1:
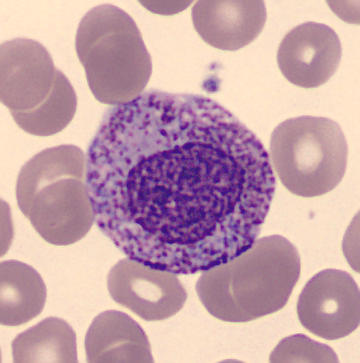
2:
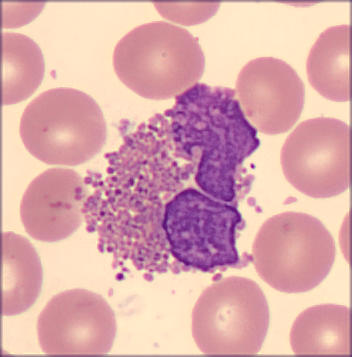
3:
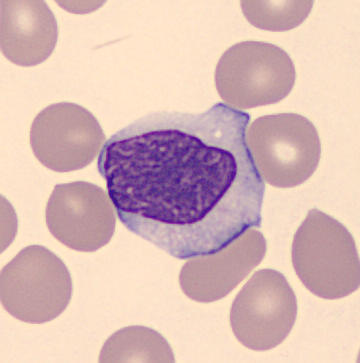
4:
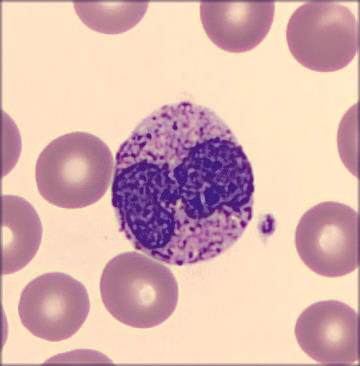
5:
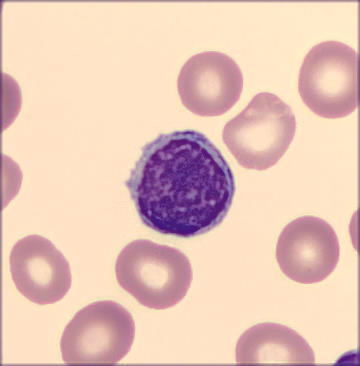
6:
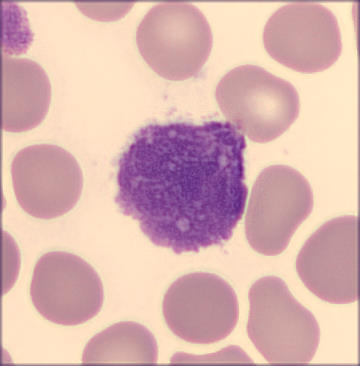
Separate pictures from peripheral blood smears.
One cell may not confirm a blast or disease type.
1: myelocyte
2: eosinophil
3: hyperbasophilic/activated lymphocyte
4: basophil
5: chronic lymphocytic leukemia cell
6: lysed cell